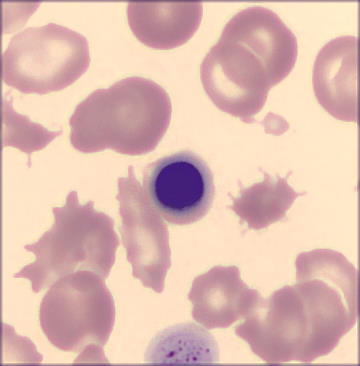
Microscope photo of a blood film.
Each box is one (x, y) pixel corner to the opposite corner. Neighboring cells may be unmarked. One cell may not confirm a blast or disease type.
Erythroblast: (147, 150) to (218, 225)